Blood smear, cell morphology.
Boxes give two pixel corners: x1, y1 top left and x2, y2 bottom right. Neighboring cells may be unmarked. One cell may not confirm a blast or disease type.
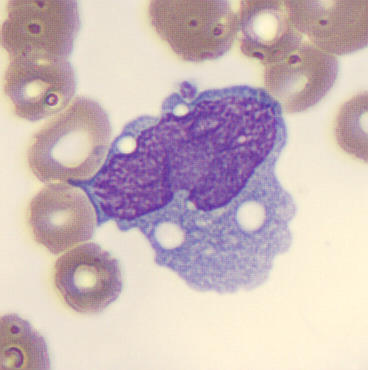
x1=85 y1=75 x2=294 y2=297: monoblast